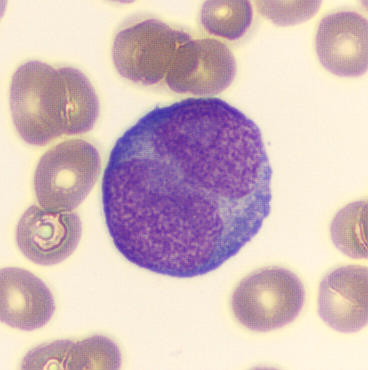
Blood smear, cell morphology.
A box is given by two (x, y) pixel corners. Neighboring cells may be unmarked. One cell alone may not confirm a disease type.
Acute promyelocytic leukemia (AML-M3) cell: (96, 94)-(277, 280)